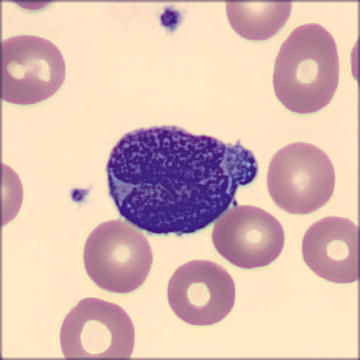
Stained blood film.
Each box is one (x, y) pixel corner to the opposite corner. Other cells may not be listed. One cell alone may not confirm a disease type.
(104, 122) to (253, 237): acute promyelocytic leukemia (AML-M3) cell